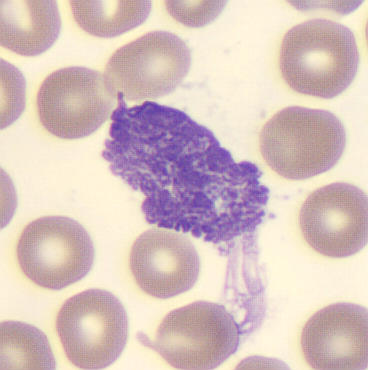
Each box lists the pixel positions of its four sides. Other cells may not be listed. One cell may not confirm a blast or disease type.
Stained blood film.
Lysed cell: left=99, top=98, right=270, bottom=245